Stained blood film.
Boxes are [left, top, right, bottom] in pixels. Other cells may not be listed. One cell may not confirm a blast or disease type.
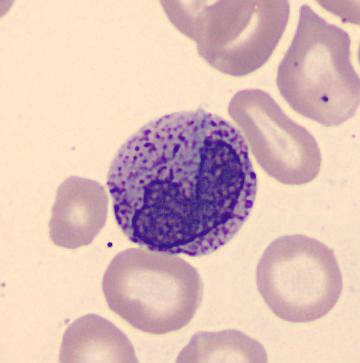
Metamyelocyte: [104, 108, 259, 258]